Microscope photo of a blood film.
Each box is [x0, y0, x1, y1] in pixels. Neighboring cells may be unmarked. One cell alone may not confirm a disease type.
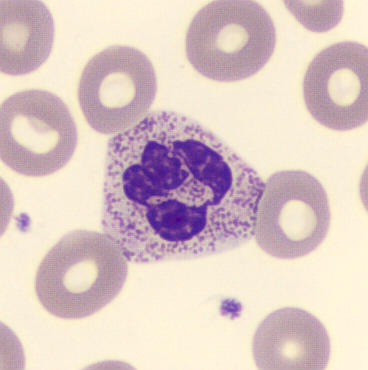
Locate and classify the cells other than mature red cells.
Neutrophil: [97, 107, 263, 265]